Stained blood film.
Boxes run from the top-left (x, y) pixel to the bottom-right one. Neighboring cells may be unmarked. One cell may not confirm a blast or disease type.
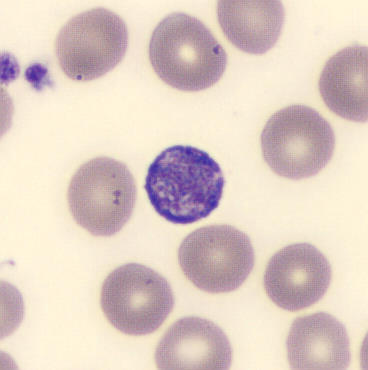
Giant platelet: (143, 140) to (226, 224)